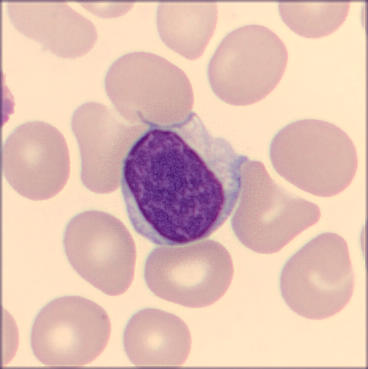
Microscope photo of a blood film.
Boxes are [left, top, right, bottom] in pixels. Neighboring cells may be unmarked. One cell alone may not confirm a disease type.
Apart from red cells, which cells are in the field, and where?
Lymphocyte: [119, 112, 241, 245]